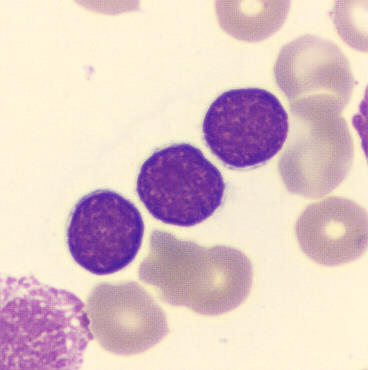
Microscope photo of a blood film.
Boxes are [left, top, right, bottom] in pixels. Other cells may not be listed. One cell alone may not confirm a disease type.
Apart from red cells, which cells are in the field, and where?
4 cells are marked: follicular lymphoma cell (3) and lysed cell (1).
Lysed cell: [0, 279, 76, 370]
Follicular lymphoma cell: [63, 186, 145, 276]
Follicular lymphoma cell: [134, 140, 226, 227]
Follicular lymphoma cell: [200, 84, 290, 168]